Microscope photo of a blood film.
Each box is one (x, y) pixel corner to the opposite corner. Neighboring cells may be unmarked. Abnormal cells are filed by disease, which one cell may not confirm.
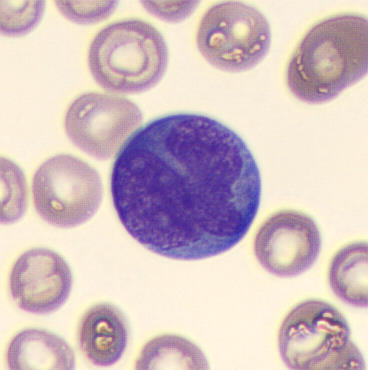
Acute promyelocytic leukemia (AML-M3) cell: (106, 107) to (268, 266)